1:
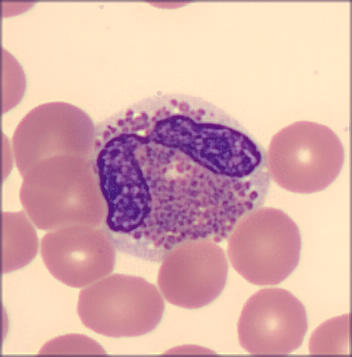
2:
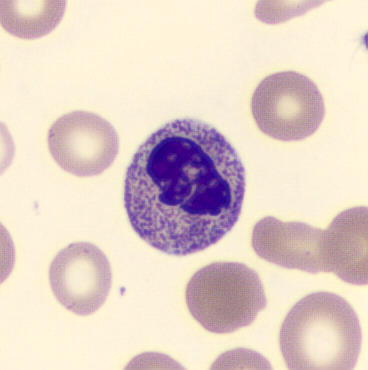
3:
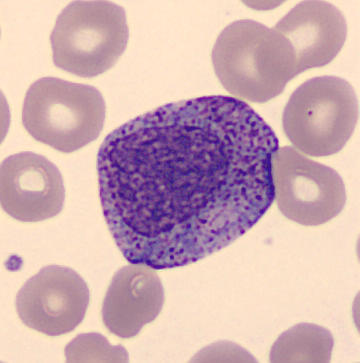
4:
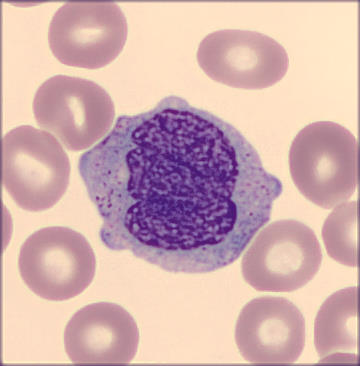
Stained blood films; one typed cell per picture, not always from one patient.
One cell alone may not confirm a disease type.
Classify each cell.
1: eosinophil
2: neutrophil
3: promyelocyte
4: monocyte